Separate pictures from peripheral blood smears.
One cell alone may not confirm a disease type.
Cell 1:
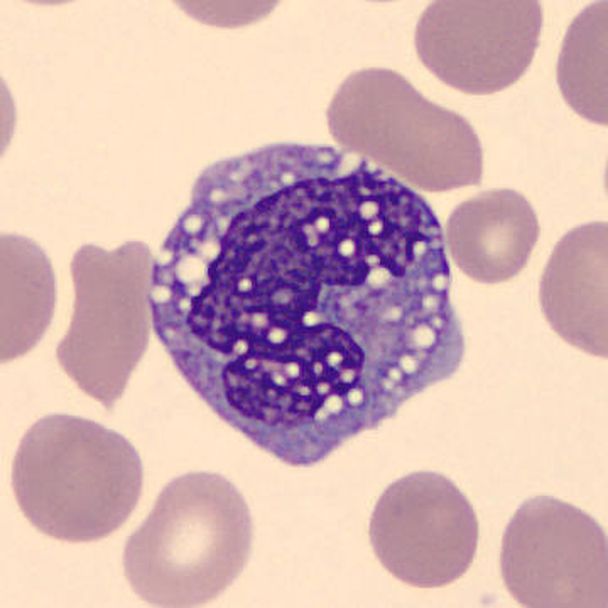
Monocyte.
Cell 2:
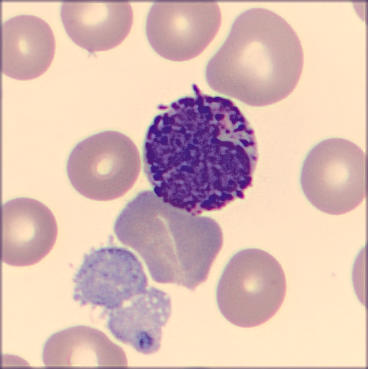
Basophil.
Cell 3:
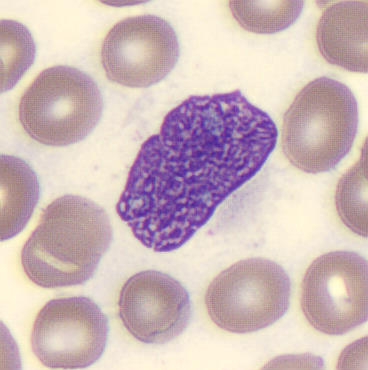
Lysed cell.
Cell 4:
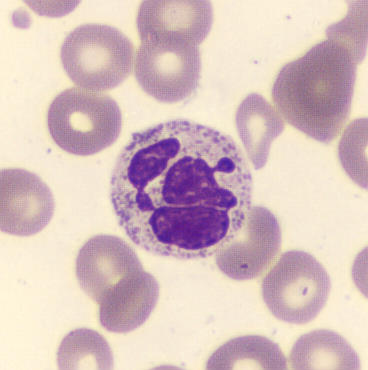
Neutrophil.
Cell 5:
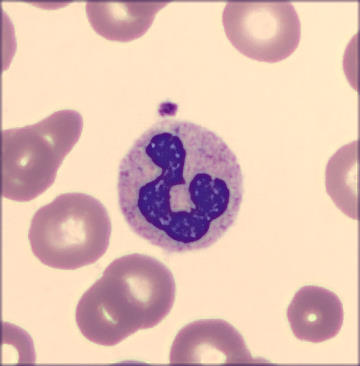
Neutrophil.
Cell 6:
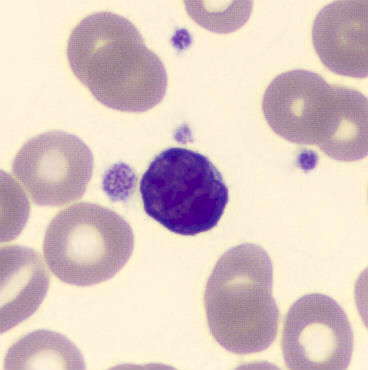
Sézary cell.